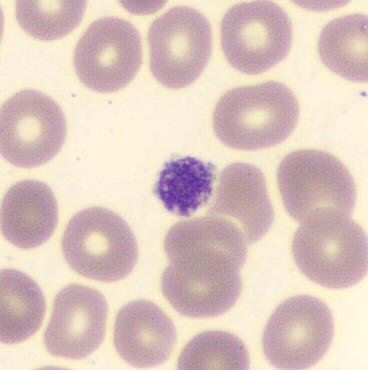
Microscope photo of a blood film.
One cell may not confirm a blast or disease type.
Cell type: giant platelet.